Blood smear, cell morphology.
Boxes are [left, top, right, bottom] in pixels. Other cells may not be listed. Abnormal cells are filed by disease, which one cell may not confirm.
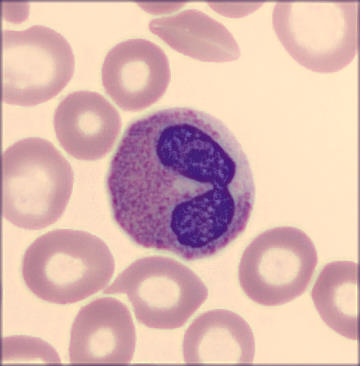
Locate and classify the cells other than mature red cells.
Eosinophil: [104, 104, 254, 259]